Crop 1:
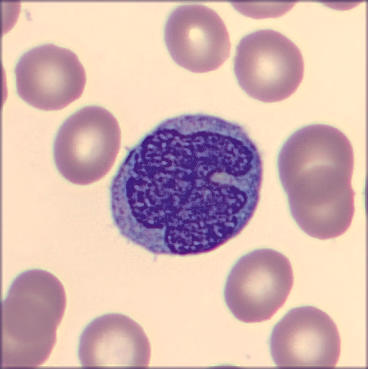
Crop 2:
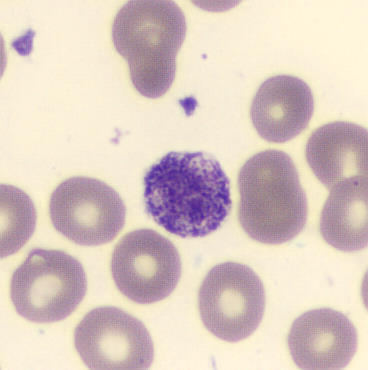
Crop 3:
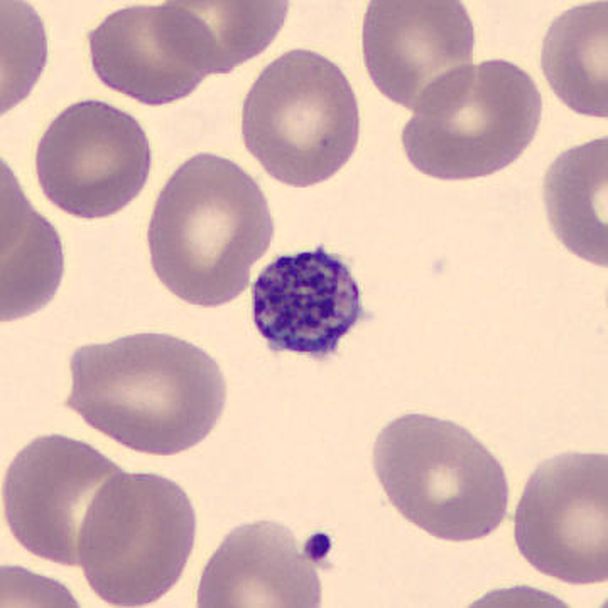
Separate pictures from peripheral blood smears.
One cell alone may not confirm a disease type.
Crop 1: monocyte
Crop 2: giant platelet
Crop 3: giant platelet